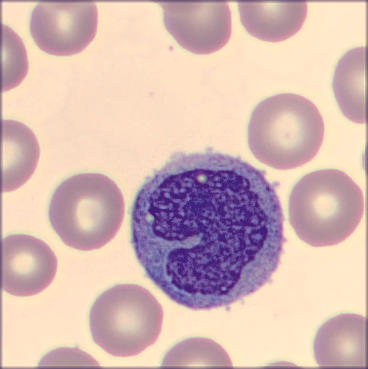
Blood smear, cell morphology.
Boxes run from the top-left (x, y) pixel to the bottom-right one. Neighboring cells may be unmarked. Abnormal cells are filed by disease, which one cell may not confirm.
(127, 149) to (286, 312): monocyte